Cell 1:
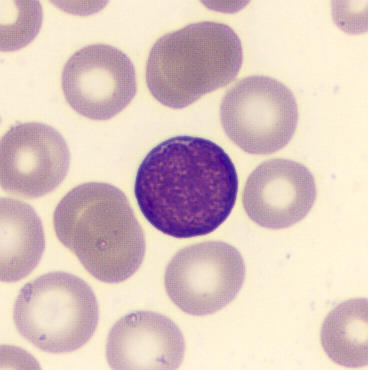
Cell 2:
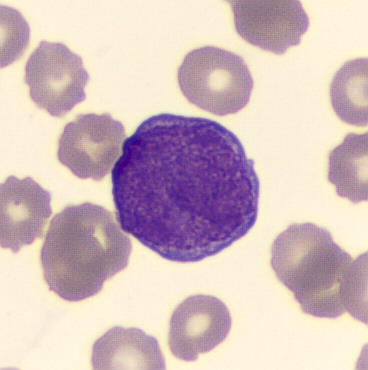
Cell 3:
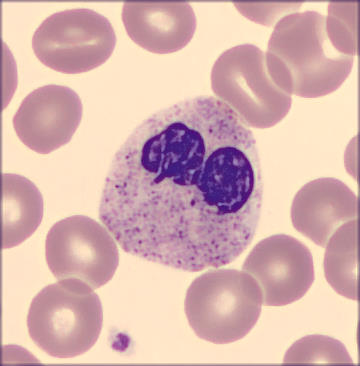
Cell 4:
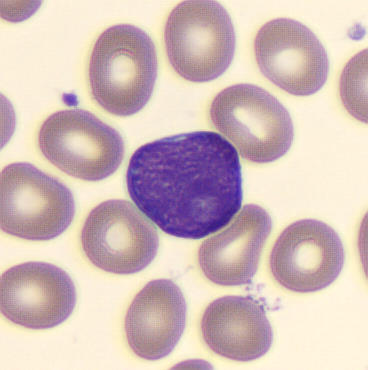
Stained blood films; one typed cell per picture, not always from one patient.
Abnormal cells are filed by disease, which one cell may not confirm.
Cell 1: mantle cell lymphoma cell
Cell 2: acute promyelocytic leukemia (AML-M3) cell
Cell 3: neutrophil
Cell 4: lymphoblast